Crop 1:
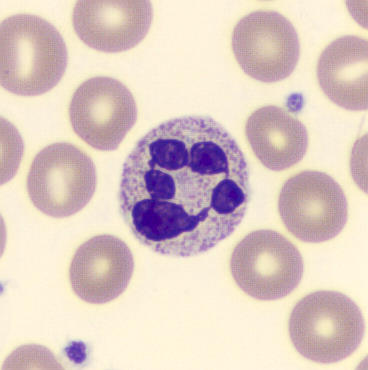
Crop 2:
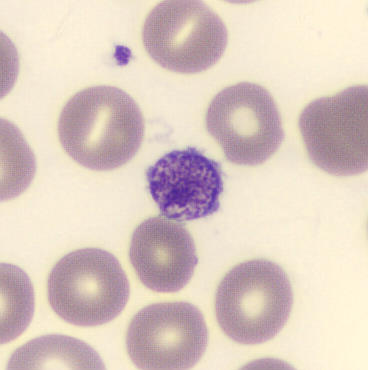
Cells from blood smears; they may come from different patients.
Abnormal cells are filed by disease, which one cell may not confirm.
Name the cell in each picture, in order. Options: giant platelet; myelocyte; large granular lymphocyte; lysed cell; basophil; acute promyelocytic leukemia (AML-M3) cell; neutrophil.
Crop 1: neutrophil
Crop 2: giant platelet